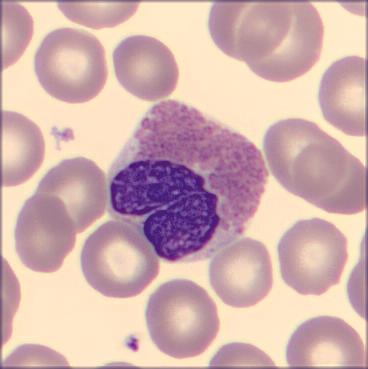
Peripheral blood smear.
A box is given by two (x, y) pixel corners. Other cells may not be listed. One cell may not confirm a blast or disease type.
Eosinophil: (105, 100)-(266, 263)